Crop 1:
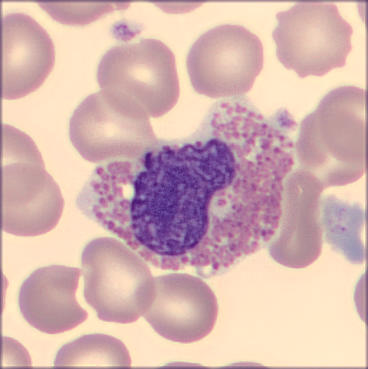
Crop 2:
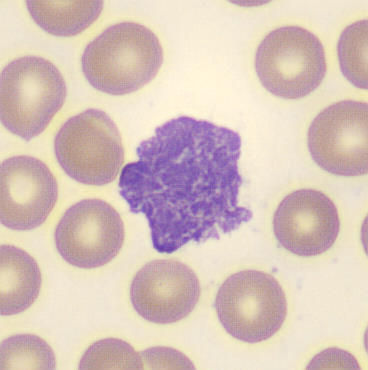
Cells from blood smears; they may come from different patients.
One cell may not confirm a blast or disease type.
Crop 1: eosinophil
Crop 2: lysed cell